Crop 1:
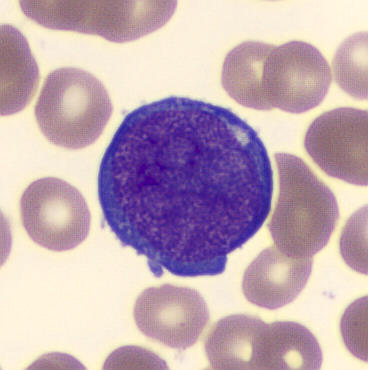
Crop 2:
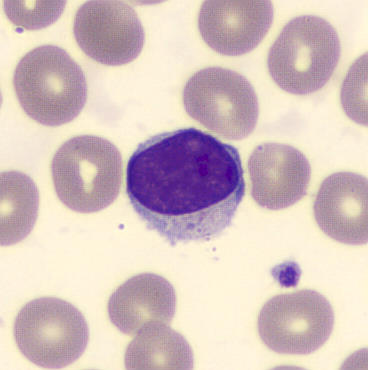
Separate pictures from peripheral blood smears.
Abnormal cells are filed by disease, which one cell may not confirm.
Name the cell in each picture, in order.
Crop 1: monoblast
Crop 2: lymphocyte